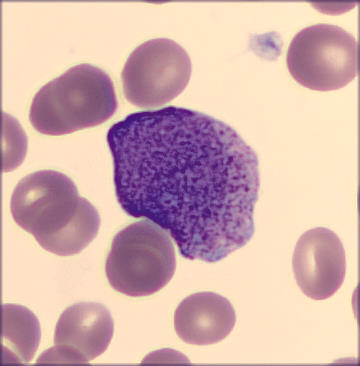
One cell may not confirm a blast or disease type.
Peripheral blood smear.
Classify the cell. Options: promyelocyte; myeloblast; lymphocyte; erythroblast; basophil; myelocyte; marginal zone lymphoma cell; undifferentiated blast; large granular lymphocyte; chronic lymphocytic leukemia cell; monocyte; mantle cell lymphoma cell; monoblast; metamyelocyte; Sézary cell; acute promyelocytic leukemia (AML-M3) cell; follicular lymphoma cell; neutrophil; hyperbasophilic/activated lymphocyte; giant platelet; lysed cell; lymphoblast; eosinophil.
This is a myeloblast.